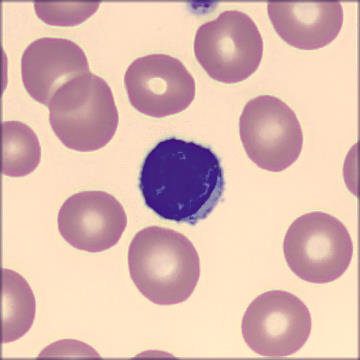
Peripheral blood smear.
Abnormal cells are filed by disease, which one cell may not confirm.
The cell is a chronic lymphocytic leukemia cell.